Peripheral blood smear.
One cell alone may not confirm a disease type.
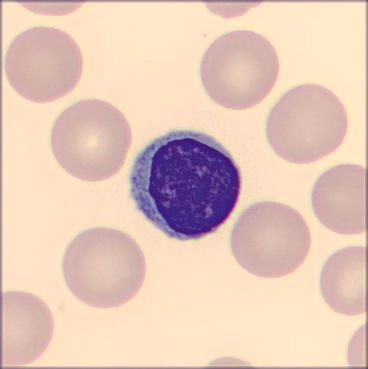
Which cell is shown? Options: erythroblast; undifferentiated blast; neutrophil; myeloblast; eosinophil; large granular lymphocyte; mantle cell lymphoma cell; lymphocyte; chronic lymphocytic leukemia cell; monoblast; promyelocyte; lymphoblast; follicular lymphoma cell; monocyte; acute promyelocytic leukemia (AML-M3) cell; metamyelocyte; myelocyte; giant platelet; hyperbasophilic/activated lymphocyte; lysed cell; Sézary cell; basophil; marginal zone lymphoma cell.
Chronic lymphocytic leukemia cell.